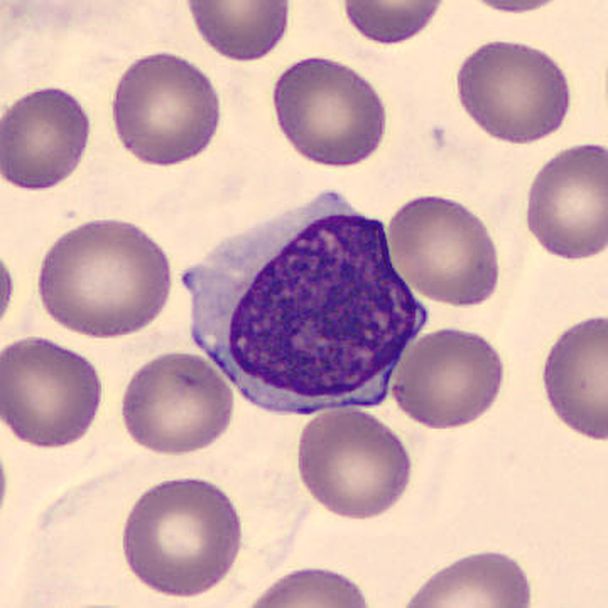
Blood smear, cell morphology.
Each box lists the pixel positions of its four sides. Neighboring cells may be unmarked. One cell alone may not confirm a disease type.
left=185, top=193, right=427, bottom=419: marginal zone lymphoma cell